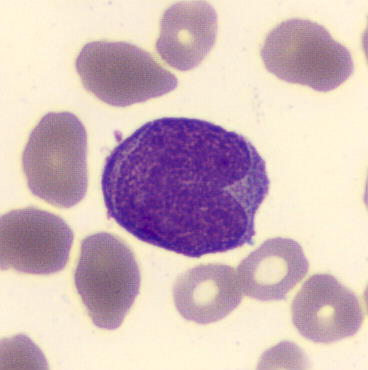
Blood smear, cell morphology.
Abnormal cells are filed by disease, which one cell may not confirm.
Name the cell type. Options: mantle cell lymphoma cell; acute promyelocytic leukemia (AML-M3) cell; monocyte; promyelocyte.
Acute promyelocytic leukemia (AML-M3) cell.